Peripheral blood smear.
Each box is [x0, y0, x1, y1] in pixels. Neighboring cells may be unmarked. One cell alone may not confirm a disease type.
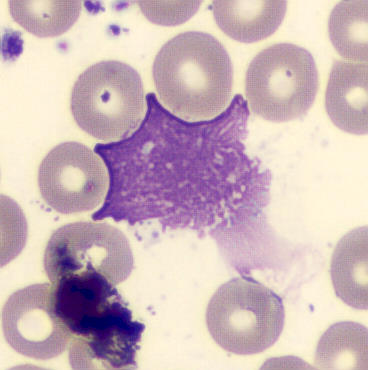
Lysed cell: [93, 94, 265, 239]